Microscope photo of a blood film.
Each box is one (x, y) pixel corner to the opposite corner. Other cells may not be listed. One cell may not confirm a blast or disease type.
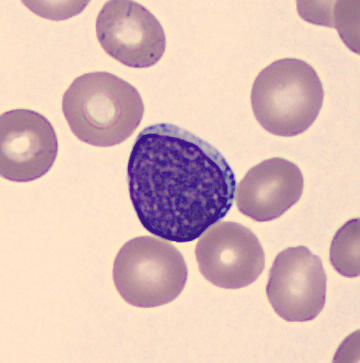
Lymphoblast: (125, 121) to (235, 243)